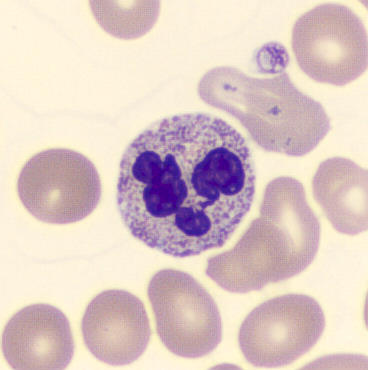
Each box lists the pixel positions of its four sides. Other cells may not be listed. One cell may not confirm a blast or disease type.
Peripheral blood smear.
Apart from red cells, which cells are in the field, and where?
Neutrophil: left=114, top=109, right=259, bottom=261